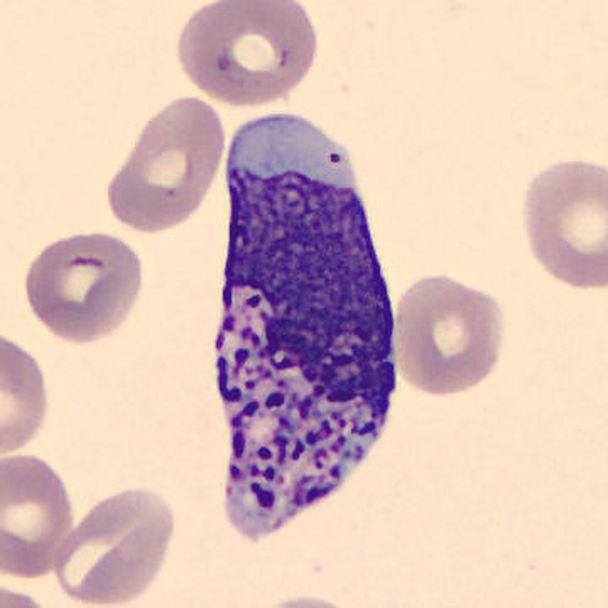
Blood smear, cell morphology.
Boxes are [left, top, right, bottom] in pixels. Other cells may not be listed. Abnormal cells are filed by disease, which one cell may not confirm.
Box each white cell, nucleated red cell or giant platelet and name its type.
Large granular lymphocyte: [217, 100, 397, 551]